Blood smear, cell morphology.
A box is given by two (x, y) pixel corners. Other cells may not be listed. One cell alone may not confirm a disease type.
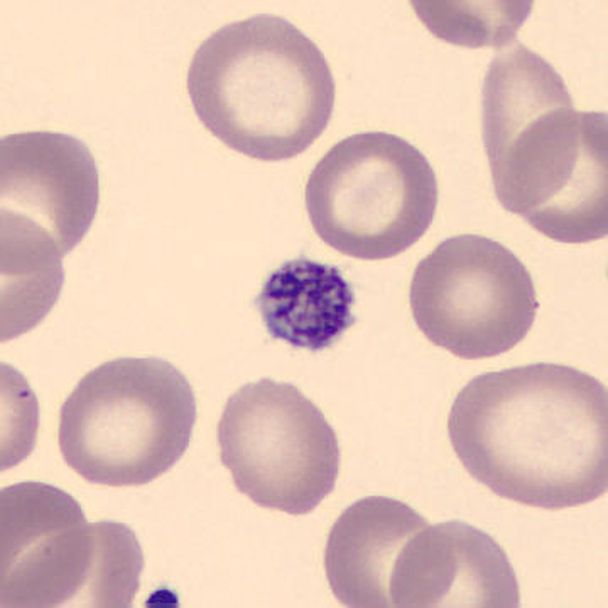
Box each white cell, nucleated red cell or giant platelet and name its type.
Giant platelet: (260, 265)-(340, 353)